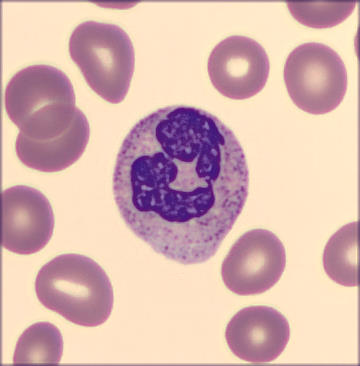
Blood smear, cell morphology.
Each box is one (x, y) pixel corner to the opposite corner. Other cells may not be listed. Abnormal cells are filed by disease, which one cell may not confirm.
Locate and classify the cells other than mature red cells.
Neutrophil: (110, 105) to (250, 265)